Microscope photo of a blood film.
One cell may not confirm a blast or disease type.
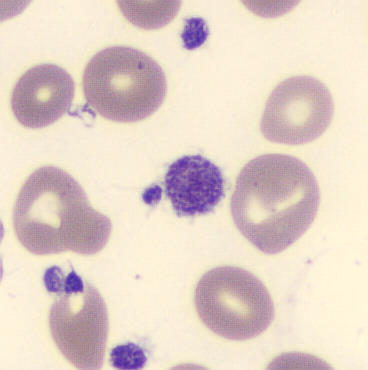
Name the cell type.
Giant platelet.